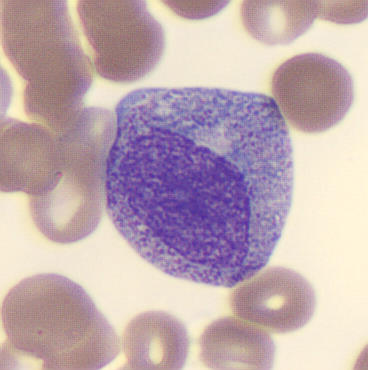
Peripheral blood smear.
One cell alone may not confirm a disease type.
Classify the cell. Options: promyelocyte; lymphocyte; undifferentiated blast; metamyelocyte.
Promyelocyte.